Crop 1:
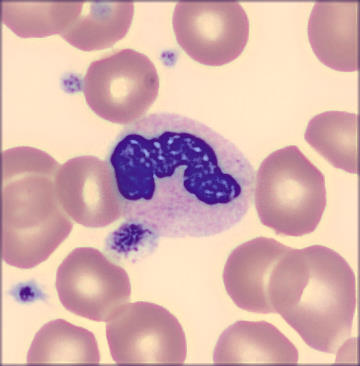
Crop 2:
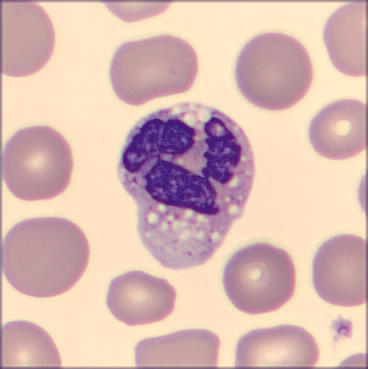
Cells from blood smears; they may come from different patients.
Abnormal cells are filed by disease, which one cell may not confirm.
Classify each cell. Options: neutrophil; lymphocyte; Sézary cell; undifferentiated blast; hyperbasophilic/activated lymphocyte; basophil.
Crop 1: neutrophil
Crop 2: neutrophil